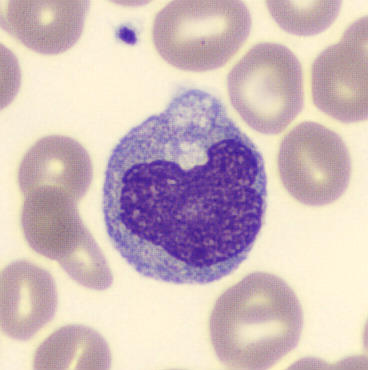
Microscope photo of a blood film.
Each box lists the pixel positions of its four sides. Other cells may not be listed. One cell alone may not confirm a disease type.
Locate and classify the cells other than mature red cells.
Monocyte: left=97, top=85, right=274, bottom=287